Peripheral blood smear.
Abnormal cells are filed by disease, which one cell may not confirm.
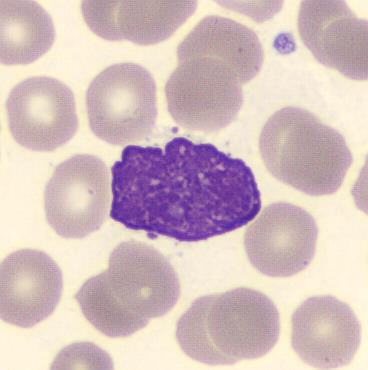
Cell type: lysed cell.